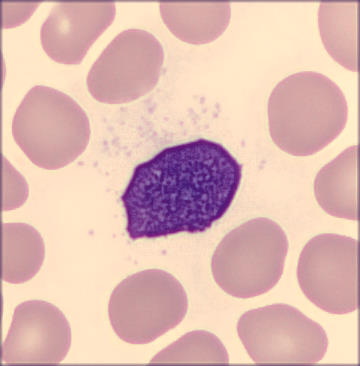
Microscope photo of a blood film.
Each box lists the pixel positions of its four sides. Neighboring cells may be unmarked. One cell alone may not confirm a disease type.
Lysed cell: left=121, top=136, right=242, bottom=239